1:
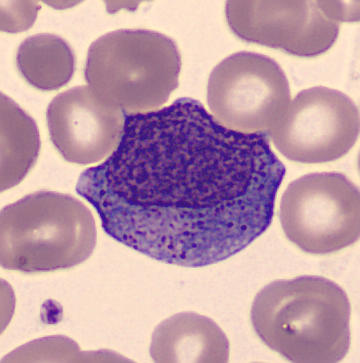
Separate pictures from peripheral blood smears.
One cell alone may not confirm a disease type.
Large granular lymphocyte.
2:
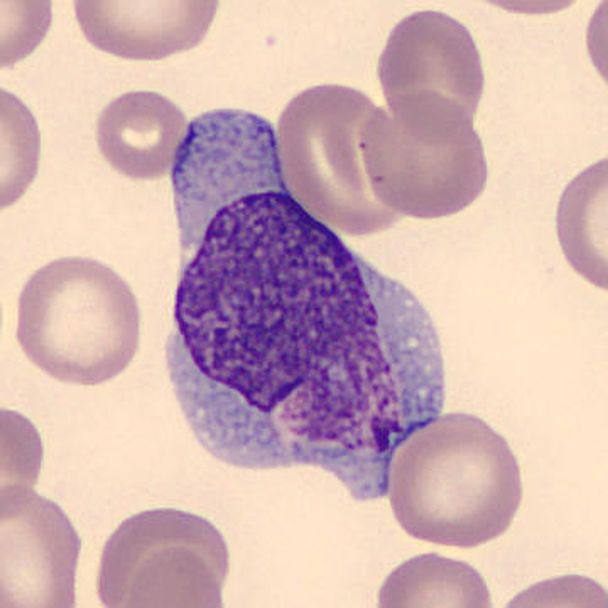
Myeloblast.
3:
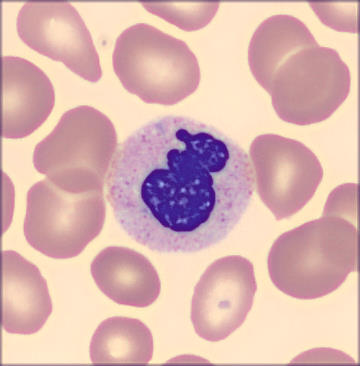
Neutrophil.
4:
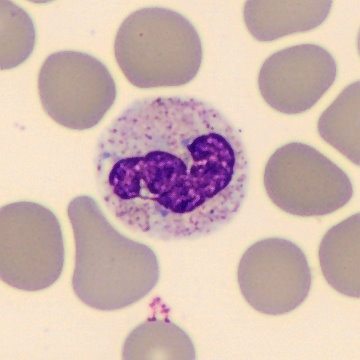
Neutrophil.